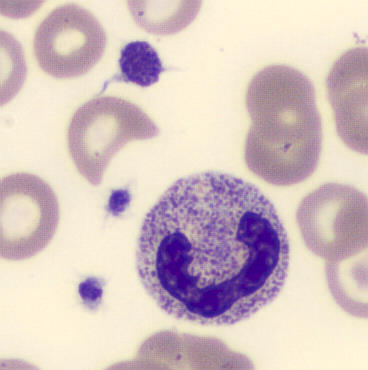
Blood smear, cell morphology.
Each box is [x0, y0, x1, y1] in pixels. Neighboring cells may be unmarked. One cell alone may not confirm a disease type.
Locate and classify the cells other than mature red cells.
Giant platelet: [85, 0, 245, 151]
Neutrophil: [124, 152, 315, 335]